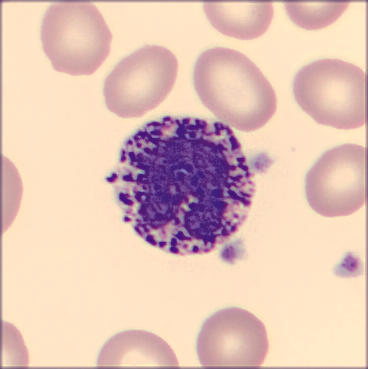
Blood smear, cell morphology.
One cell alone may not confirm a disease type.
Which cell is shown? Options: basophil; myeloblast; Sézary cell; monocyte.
Basophil.